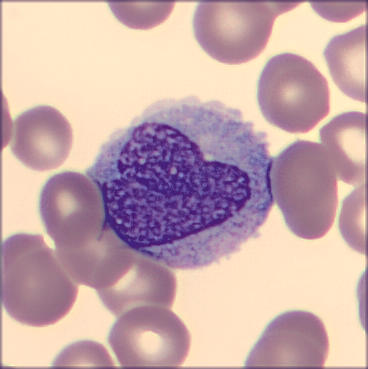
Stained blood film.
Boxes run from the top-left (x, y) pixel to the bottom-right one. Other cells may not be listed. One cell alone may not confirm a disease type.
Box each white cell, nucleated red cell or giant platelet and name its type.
Monocyte: (88, 95) to (275, 272)